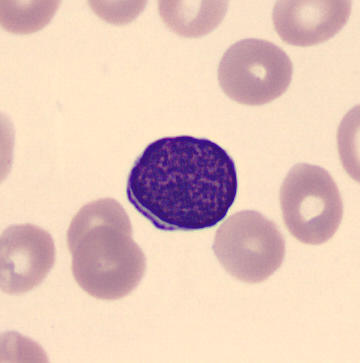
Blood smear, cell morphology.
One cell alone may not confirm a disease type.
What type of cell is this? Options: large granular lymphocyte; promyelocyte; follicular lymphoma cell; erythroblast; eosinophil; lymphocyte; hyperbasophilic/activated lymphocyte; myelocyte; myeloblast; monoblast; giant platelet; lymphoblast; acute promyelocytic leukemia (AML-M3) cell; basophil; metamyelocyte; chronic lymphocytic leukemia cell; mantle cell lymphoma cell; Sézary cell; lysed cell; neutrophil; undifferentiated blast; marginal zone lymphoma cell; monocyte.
Lymphocyte.